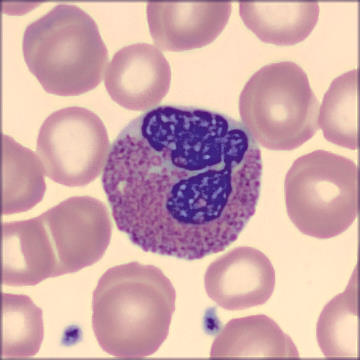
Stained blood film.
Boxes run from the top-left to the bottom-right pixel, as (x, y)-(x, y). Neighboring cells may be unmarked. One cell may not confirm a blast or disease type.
Eosinophil: (101, 103)-(264, 262)